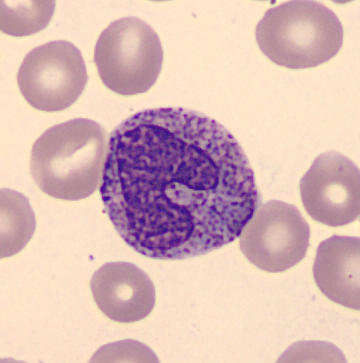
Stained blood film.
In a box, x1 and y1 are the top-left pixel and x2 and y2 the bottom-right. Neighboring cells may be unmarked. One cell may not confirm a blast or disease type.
x1=97 y1=104 x2=258 y2=262: metamyelocyte